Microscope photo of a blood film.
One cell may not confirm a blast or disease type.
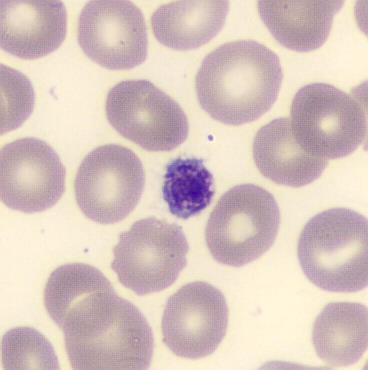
The cell is a giant platelet.